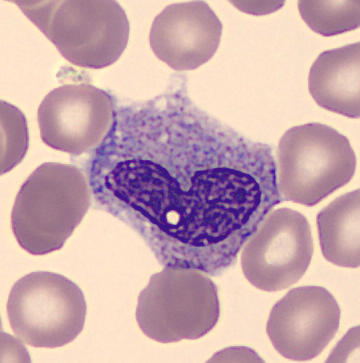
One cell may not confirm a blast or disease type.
Microscope photo of a blood film.
Classified as a metamyelocyte.